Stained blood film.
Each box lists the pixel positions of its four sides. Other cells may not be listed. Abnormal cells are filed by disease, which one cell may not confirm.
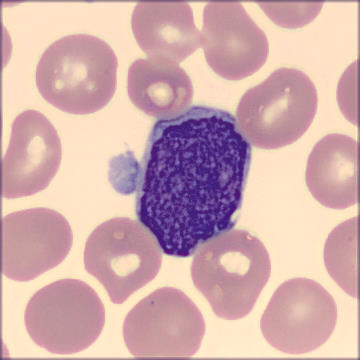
Undifferentiated blast: left=134, top=104, right=252, bottom=257